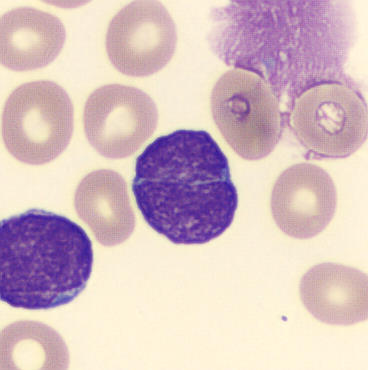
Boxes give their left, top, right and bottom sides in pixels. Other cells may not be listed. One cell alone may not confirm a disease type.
Peripheral blood smear.
3 cells are marked: mantle cell lymphoma cell (2) and lysed cell (1).
Mantle cell lymphoma cell: left=0, top=205, right=94, bottom=313
Mantle cell lymphoma cell: left=130, top=125, right=241, bottom=248
Lysed cell: left=204, top=0, right=354, bottom=118